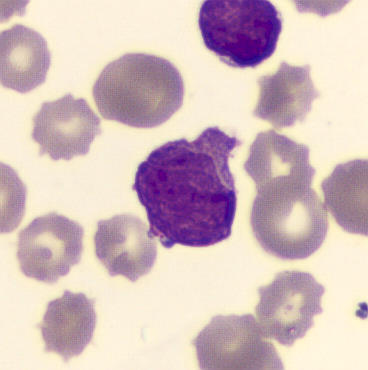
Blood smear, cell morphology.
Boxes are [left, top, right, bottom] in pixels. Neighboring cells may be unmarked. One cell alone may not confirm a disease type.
[133, 124, 240, 249]: acute promyelocytic leukemia (AML-M3) cell